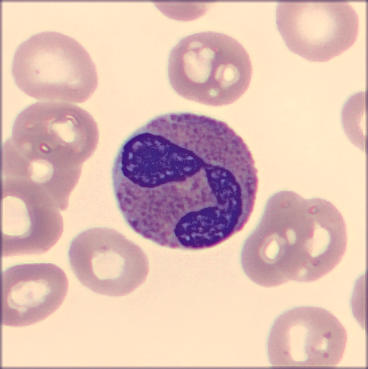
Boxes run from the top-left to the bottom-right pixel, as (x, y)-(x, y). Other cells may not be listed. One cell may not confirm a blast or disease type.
Peripheral blood smear.
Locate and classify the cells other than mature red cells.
Eosinophil: (109, 108)-(259, 252)